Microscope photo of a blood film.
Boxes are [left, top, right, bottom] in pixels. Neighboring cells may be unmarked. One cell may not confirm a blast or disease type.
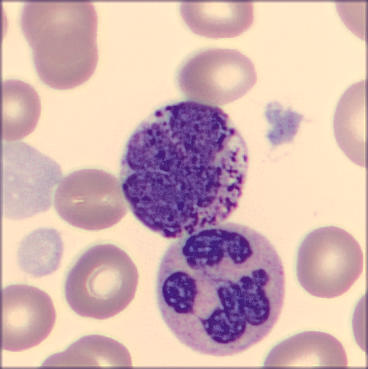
Basophil: [117, 84, 249, 227]
Neutrophil: [146, 225, 303, 367]